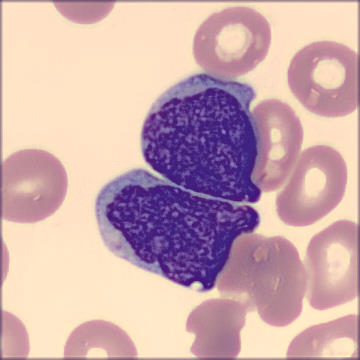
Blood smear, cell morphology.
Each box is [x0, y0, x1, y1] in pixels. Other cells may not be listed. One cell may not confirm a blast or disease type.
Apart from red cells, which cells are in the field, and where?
Undifferentiated blast: [92, 165, 258, 290]
Undifferentiated blast: [140, 70, 264, 201]